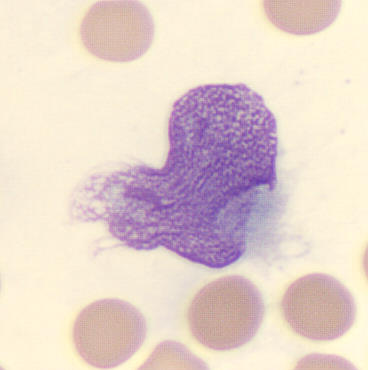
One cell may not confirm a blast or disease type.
Peripheral blood smear.
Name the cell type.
This is a lysed cell.